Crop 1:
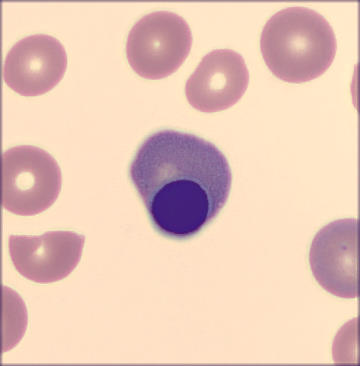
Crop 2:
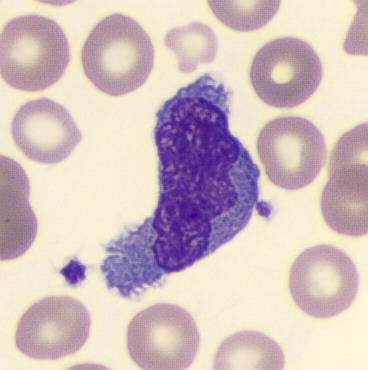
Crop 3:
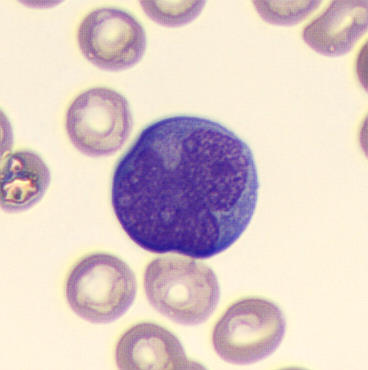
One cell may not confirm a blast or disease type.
Separate pictures from peripheral blood smears.
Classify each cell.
Crop 1: erythroblast
Crop 2: monocyte
Crop 3: acute promyelocytic leukemia (AML-M3) cell